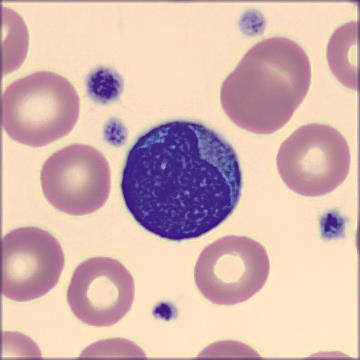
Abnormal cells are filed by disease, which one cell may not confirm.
Peripheral blood smear.
The cell is an undifferentiated blast.